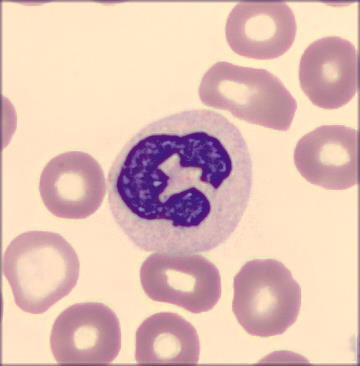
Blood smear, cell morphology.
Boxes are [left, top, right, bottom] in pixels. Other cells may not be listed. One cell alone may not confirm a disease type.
Neutrophil: [106, 105, 253, 254]